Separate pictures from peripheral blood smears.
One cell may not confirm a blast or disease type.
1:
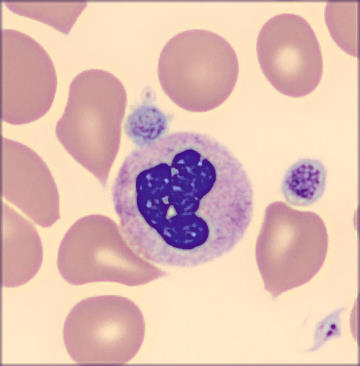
Neutrophil.
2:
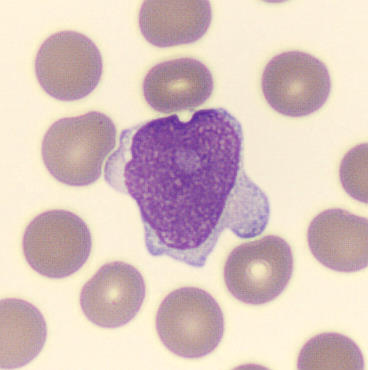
Undifferentiated blast.
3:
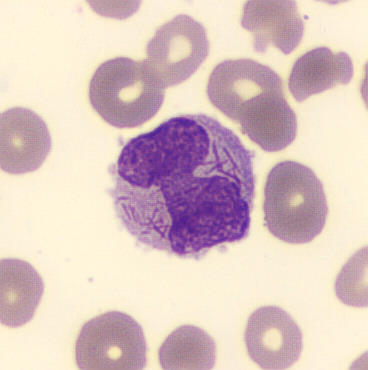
Acute promyelocytic leukemia (AML-M3) cell.